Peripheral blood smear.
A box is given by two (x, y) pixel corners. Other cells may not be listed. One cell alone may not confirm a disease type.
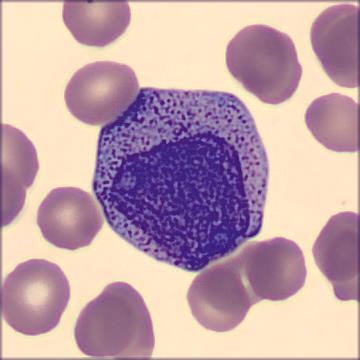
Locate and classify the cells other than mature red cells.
Acute promyelocytic leukemia (AML-M3) cell: (89, 83)-(271, 273)